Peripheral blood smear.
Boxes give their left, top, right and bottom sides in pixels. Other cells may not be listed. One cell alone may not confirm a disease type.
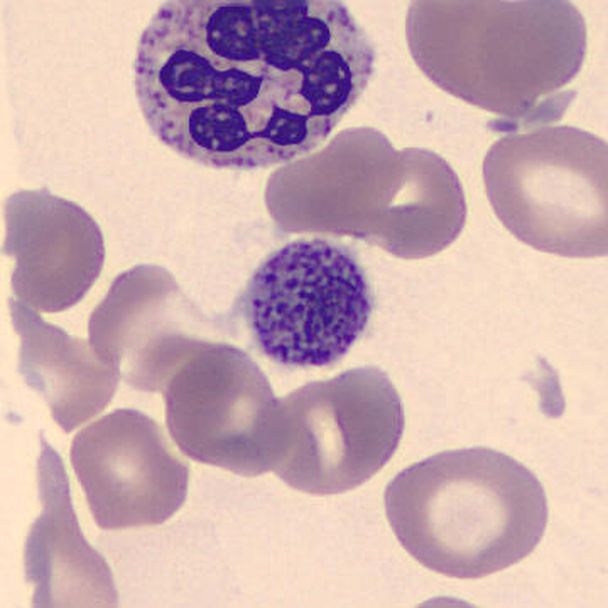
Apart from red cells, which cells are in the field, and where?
Neutrophil: left=130, top=0, right=378, bottom=173
Giant platelet: left=236, top=236, right=375, bottom=369